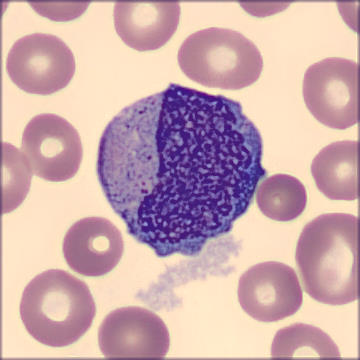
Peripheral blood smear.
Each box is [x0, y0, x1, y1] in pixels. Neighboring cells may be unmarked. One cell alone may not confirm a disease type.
Acute promyelocytic leukemia (AML-M3) cell: [97, 84, 264, 284]